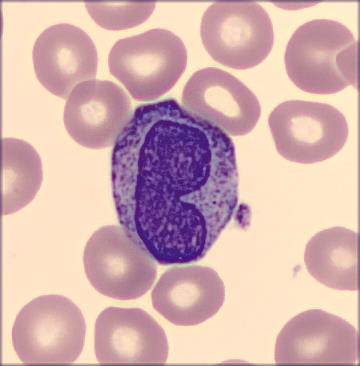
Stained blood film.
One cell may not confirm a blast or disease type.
Cell type: metamyelocyte.